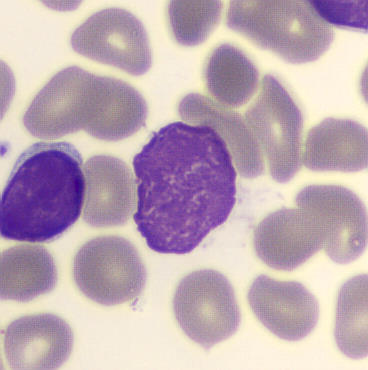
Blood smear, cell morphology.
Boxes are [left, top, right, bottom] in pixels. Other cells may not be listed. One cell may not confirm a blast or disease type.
[2, 126, 87, 240]: lymphocyte
[130, 120, 237, 256]: lysed cell